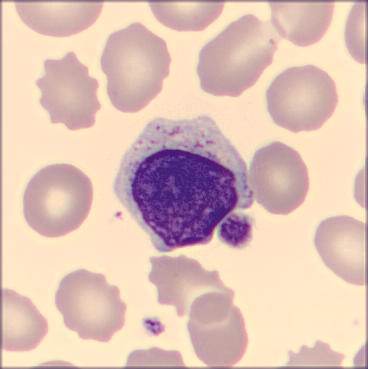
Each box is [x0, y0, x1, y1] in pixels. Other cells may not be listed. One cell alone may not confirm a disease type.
Stained blood film.
Large granular lymphocyte: [116, 114, 249, 254]